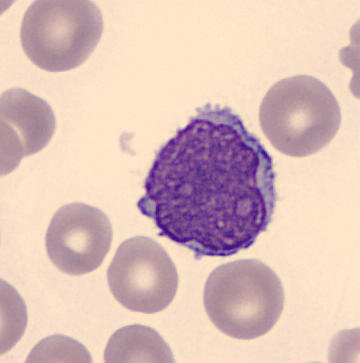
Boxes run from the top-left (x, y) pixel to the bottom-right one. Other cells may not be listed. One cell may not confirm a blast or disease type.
Microscope photo of a blood film.
(136, 104) to (277, 260): mantle cell lymphoma cell